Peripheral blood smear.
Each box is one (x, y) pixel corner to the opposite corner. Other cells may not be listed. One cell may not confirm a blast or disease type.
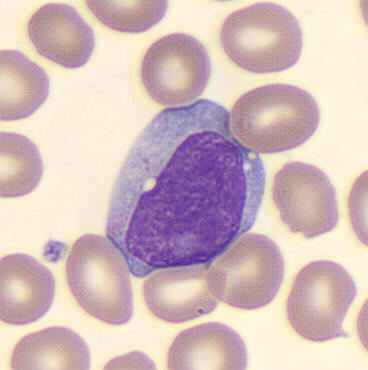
Lymphoblast: (103, 98) to (268, 281)